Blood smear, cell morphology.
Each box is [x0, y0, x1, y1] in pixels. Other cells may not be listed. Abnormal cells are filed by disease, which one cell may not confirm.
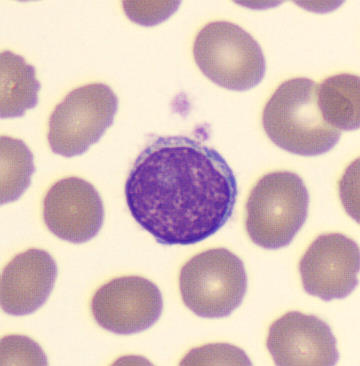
Lymphocyte: [122, 128, 239, 247]